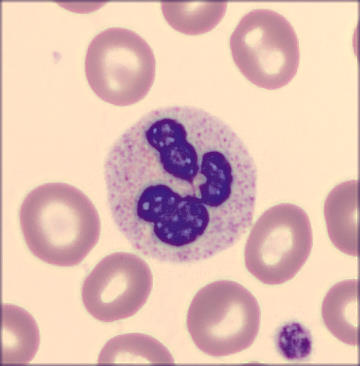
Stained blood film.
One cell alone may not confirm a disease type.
Classified as a neutrophil.